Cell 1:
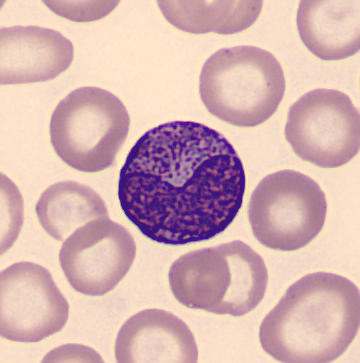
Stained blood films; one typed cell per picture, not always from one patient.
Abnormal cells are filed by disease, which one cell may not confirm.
Metamyelocyte.
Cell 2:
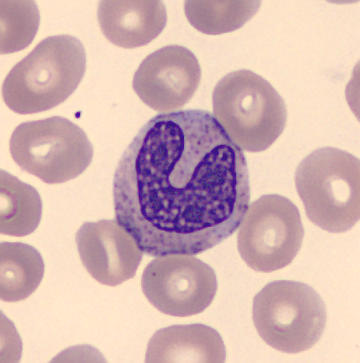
Metamyelocyte.
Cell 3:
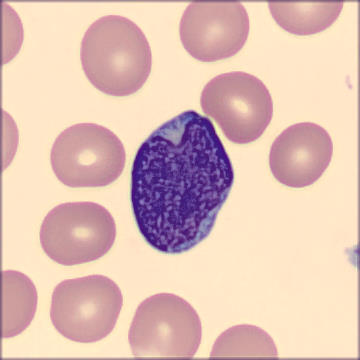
Undifferentiated blast.